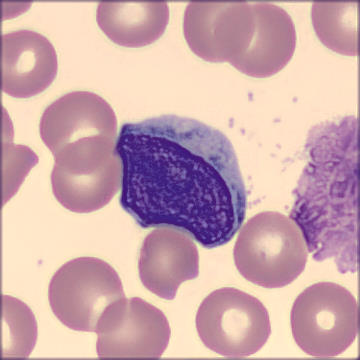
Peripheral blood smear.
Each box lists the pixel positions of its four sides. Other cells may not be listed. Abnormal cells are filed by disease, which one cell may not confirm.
Chronic lymphocytic leukemia cell: left=115, top=113, right=249, bottom=250
Lysed cell: left=288, top=102, right=360, bottom=284